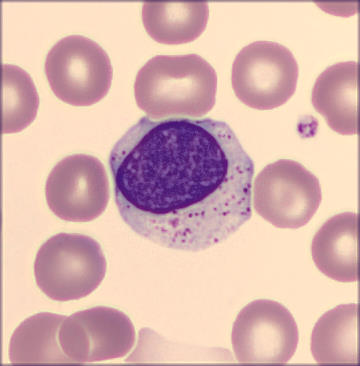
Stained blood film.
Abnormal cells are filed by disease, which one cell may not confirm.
Classified as a large granular lymphocyte.